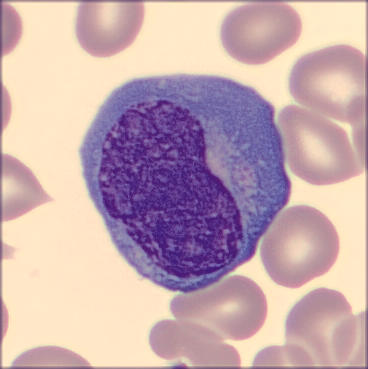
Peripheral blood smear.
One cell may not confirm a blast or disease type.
Hyperbasophilic/activated lymphocyte.